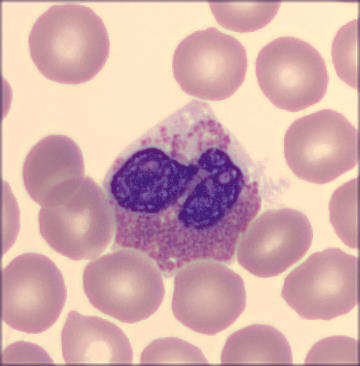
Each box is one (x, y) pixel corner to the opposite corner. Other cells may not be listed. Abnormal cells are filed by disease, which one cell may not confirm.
Blood smear, cell morphology.
Eosinophil: (101, 101) to (264, 278)